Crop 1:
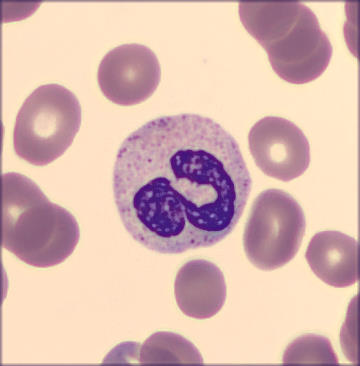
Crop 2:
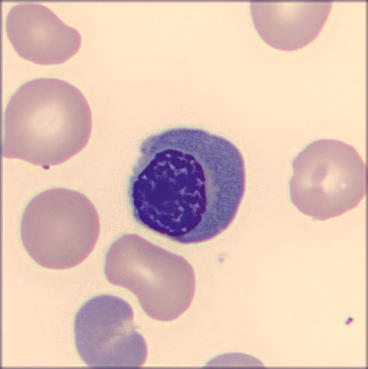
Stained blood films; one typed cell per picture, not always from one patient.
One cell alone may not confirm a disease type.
Crop 1: neutrophil
Crop 2: erythroblast